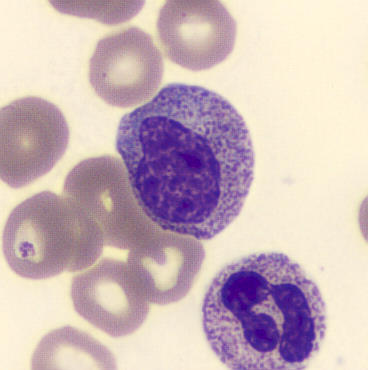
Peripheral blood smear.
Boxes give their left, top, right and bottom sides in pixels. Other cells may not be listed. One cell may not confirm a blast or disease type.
Myelocyte: left=114, top=81, right=259, bottom=242
Neutrophil: left=167, top=245, right=349, bottom=366